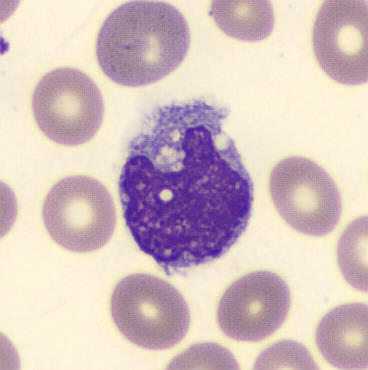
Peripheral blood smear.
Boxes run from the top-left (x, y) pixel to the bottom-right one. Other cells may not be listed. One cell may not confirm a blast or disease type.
Monocyte: (112, 99) to (257, 277)